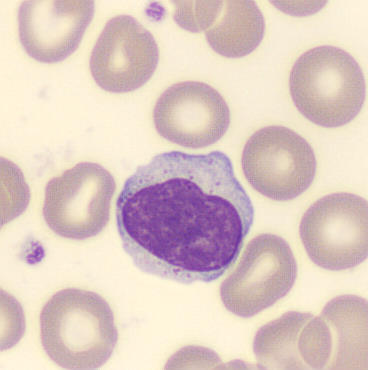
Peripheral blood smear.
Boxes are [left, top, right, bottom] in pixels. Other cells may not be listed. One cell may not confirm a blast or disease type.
[112, 146, 254, 287]: large granular lymphocyte